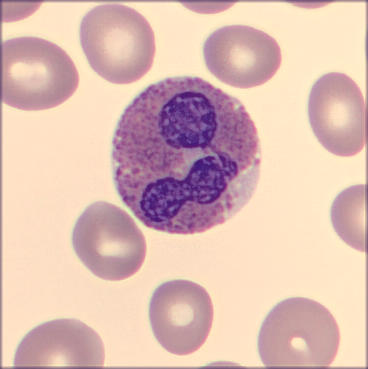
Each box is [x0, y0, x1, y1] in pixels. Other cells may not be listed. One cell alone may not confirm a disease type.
Blood smear, cell morphology.
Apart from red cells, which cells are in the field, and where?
Eosinophil: [108, 73, 262, 236]